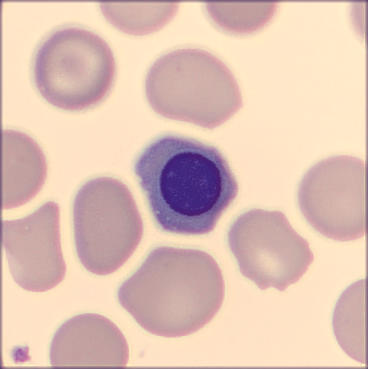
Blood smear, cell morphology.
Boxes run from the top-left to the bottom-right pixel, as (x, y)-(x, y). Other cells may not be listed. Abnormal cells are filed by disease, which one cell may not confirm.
(134, 132)-(236, 236): erythroblast